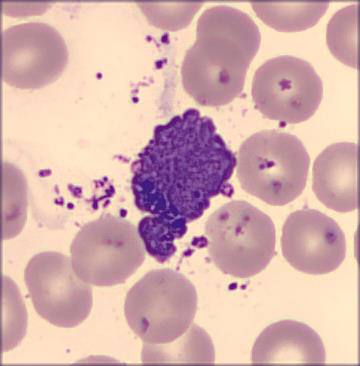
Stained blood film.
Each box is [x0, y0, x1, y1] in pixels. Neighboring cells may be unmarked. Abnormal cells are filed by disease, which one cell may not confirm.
[128, 106, 237, 255]: lysed cell